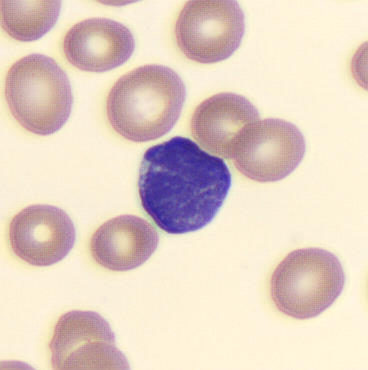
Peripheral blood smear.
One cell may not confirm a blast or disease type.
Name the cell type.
This is a lymphoblast.